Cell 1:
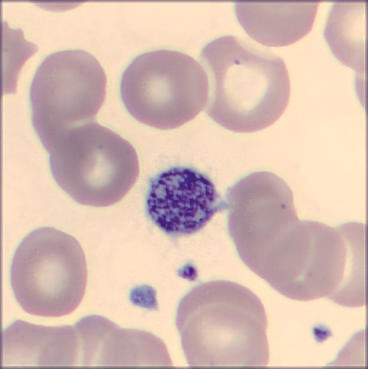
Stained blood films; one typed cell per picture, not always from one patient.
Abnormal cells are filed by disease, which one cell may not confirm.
Giant platelet.
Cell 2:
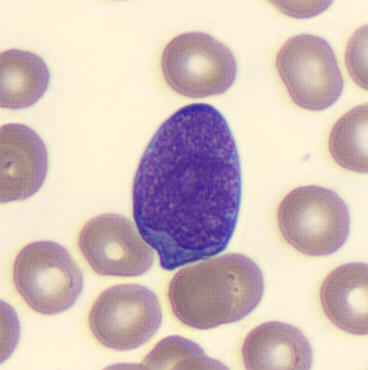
Myeloblast.
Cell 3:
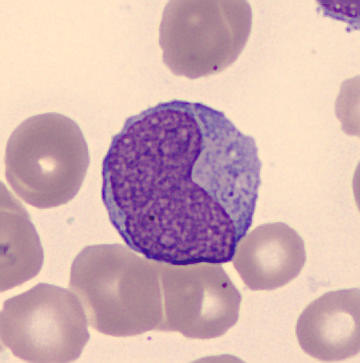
Mantle cell lymphoma cell.
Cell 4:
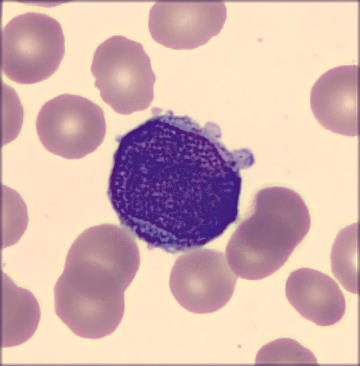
Acute promyelocytic leukemia (AML-M3) cell.